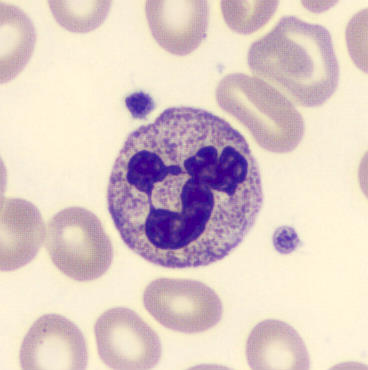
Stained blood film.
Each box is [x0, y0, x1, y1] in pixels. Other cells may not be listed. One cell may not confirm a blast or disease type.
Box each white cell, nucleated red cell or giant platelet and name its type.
Neutrophil: [103, 104, 265, 271]